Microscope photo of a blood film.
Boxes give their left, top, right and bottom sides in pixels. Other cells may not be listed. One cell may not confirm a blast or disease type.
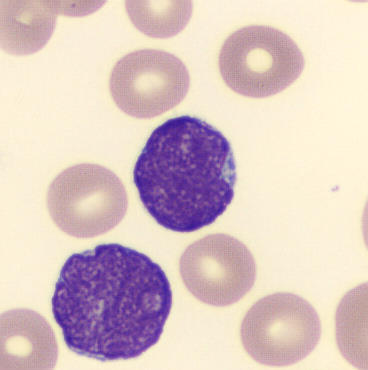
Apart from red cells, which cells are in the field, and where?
Mantle cell lymphoma cell: left=51, top=239, right=172, bottom=363
Mantle cell lymphoma cell: left=131, top=113, right=239, bottom=234